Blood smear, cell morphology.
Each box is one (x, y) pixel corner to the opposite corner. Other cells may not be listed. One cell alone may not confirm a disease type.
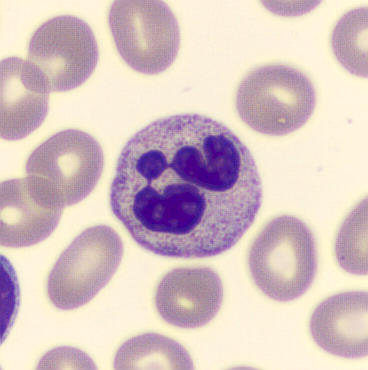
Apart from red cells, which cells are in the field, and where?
Neutrophil: (111, 114) to (258, 260)